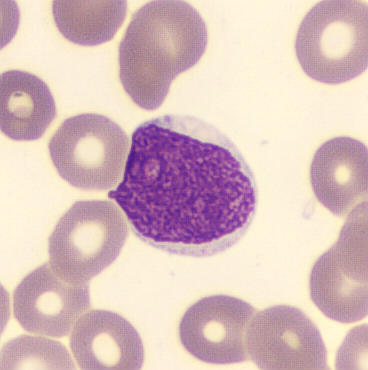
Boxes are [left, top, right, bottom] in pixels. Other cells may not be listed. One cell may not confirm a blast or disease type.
Stained blood film.
Myeloblast: [108, 112, 260, 260]